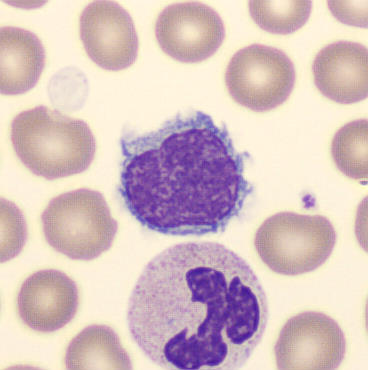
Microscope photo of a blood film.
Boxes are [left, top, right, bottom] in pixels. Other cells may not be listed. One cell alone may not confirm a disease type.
Neutrophil: [123, 236, 270, 370]